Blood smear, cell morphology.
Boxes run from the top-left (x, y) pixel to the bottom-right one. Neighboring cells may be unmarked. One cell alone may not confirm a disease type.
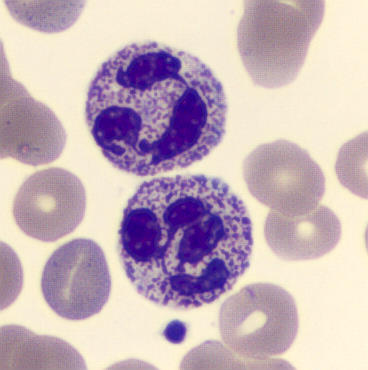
(83, 36) to (229, 179): neutrophil